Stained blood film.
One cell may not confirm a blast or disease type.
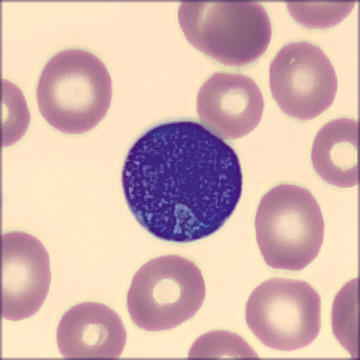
Cell type: undifferentiated blast.